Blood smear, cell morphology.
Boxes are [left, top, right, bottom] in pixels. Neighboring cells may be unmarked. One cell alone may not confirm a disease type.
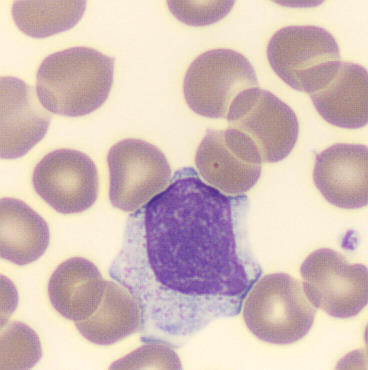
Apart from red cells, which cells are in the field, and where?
Large granular lymphocyte: [110, 164, 261, 337]